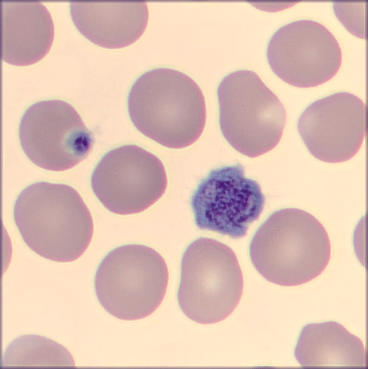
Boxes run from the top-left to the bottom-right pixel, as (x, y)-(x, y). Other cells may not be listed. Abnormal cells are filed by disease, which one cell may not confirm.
Stained blood film.
Giant platelet: (188, 161)-(263, 238)